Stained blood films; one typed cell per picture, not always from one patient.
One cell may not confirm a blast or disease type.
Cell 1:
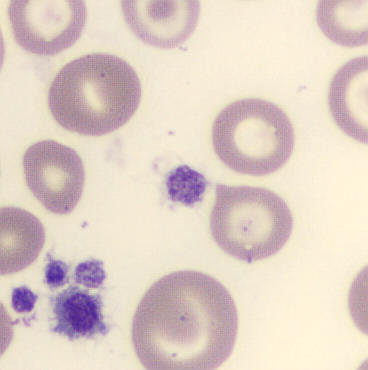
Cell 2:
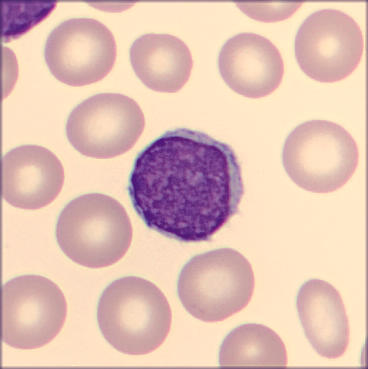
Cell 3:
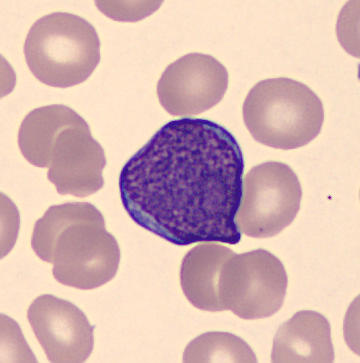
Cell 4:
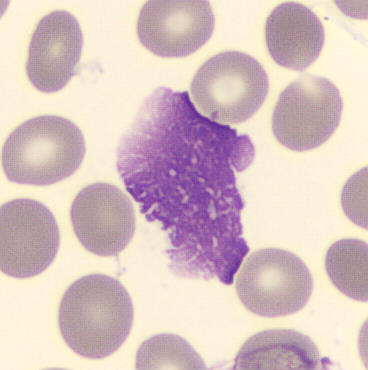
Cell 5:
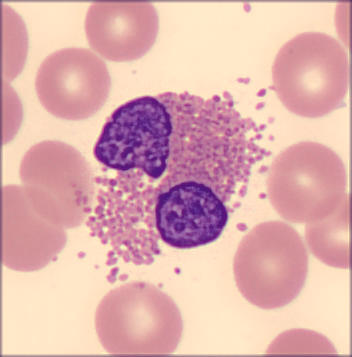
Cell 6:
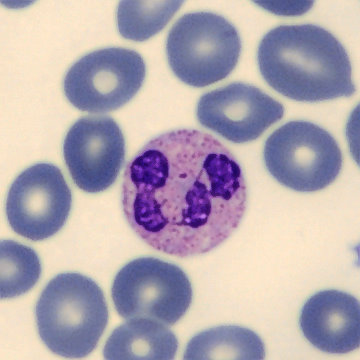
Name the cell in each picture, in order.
Cell 1: giant platelet
Cell 2: marginal zone lymphoma cell
Cell 3: myeloblast
Cell 4: lysed cell
Cell 5: eosinophil
Cell 6: neutrophil